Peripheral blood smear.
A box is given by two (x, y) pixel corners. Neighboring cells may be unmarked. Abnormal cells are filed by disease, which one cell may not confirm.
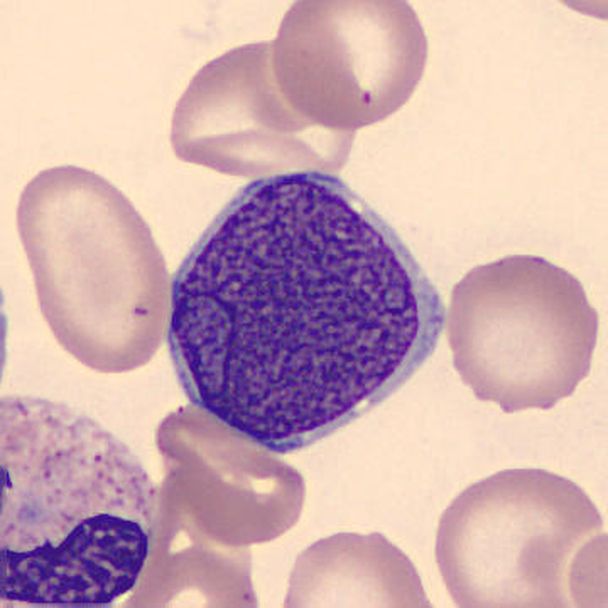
Myeloblast: (164, 169)-(443, 454)